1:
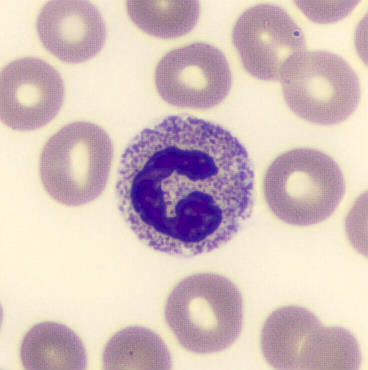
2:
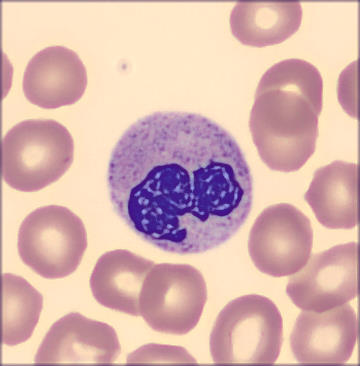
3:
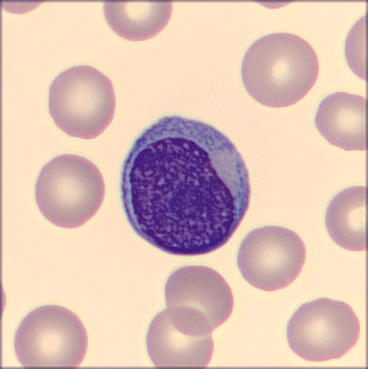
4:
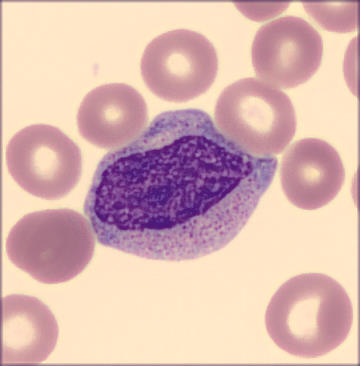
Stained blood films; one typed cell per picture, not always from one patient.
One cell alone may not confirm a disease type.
1: neutrophil
2: neutrophil
3: chronic lymphocytic leukemia cell
4: myelocyte